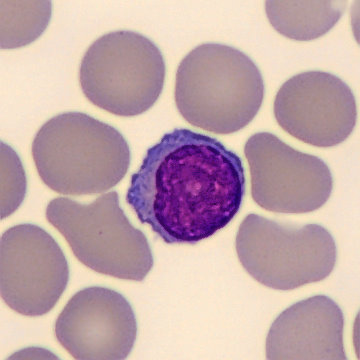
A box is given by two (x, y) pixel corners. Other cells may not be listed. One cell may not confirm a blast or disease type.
Microscope photo of a blood film.
Lymphocyte: (126, 124)-(247, 247)